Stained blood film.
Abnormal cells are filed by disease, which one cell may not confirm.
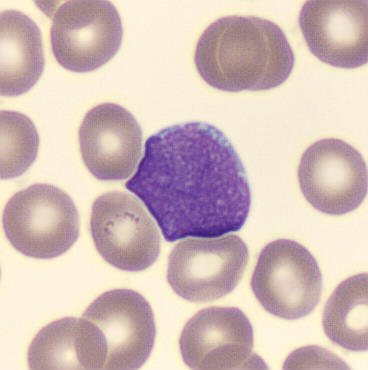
Cell type: undifferentiated blast.